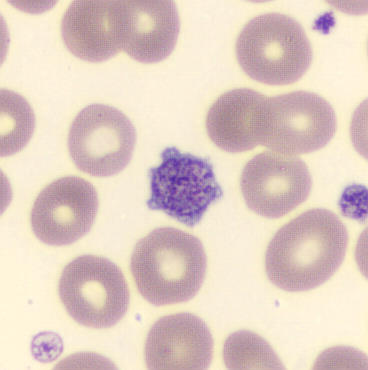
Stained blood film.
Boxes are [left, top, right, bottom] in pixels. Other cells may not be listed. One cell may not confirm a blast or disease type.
Giant platelet: [144, 145, 222, 227]